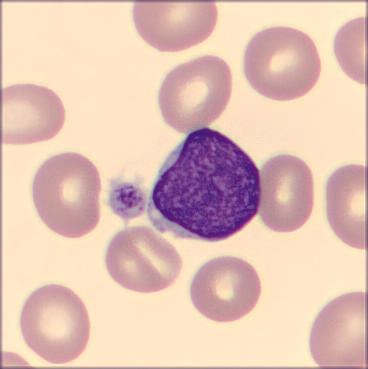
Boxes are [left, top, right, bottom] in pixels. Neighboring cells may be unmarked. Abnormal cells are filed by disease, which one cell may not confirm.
Blood smear, cell morphology.
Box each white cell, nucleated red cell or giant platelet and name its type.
Lymphoblast: [149, 125, 261, 243]